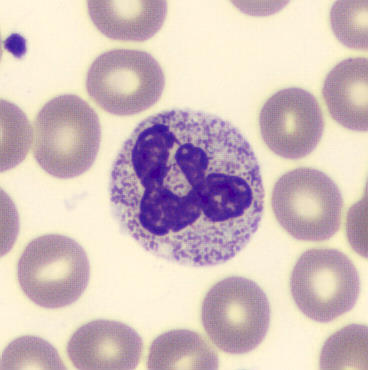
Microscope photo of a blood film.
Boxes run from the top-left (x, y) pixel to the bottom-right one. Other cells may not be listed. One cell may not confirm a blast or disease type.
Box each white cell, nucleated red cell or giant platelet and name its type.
Neutrophil: (105, 106) to (268, 270)